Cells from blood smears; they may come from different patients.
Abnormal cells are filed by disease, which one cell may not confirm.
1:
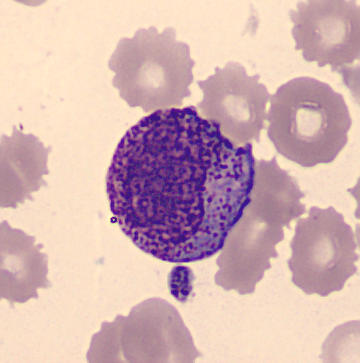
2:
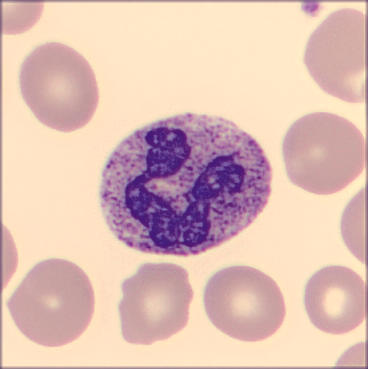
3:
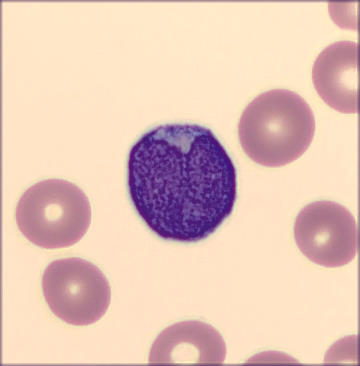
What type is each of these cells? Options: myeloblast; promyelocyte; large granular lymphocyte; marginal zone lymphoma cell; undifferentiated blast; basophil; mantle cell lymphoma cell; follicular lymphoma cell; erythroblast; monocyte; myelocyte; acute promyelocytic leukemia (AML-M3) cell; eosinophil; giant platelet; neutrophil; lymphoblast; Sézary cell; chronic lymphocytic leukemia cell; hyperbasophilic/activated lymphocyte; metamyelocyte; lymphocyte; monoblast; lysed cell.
1: promyelocyte
2: neutrophil
3: lymphoblast